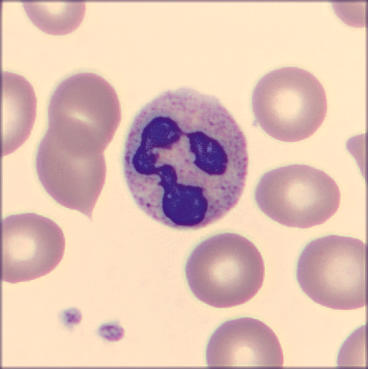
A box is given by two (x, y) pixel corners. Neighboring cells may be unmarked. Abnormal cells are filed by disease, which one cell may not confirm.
Peripheral blood smear.
Neutrophil: (121, 85)-(249, 229)